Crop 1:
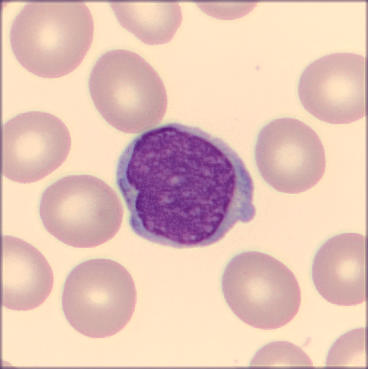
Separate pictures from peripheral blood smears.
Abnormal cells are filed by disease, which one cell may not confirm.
Lymphocyte.
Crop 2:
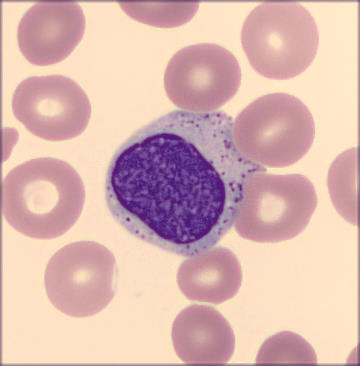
Large granular lymphocyte.